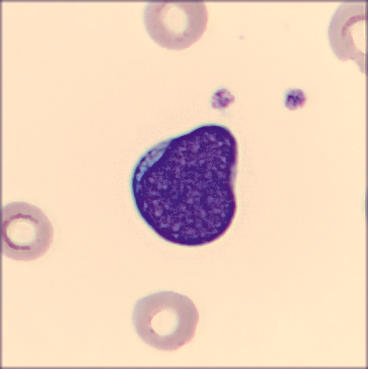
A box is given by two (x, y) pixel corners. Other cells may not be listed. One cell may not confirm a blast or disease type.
Stained blood film.
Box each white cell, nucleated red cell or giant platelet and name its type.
Lymphoblast: (128, 122)-(239, 248)